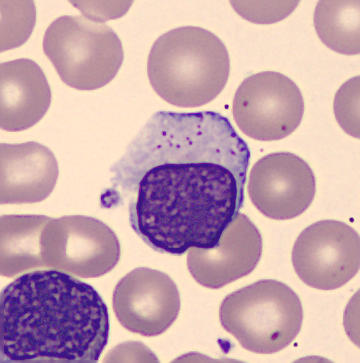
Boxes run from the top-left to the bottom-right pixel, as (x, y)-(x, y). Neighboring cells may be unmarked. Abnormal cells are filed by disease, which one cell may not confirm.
Microscope photo of a blood film.
(107, 109)-(249, 256): large granular lymphocyte